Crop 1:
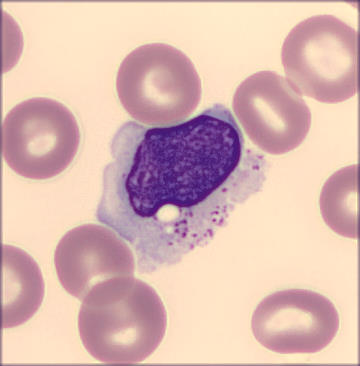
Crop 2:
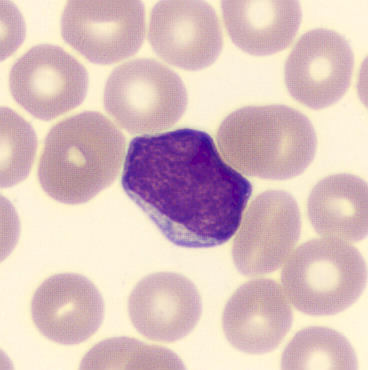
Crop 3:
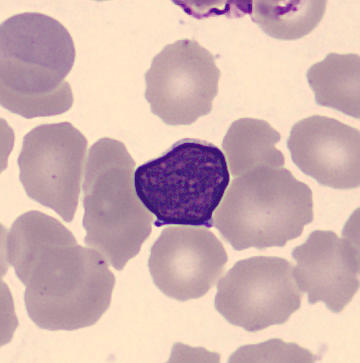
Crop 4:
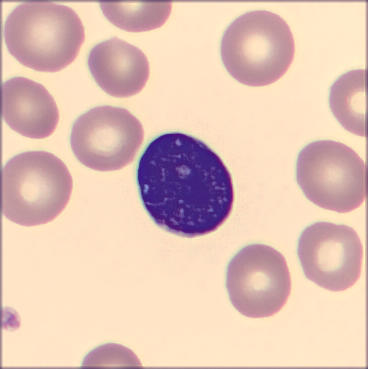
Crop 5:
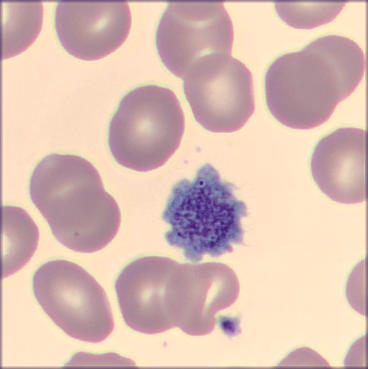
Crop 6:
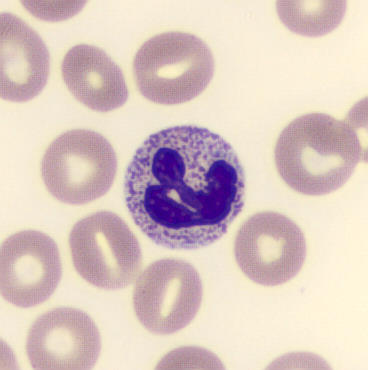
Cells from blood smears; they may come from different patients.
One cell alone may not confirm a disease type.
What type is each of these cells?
Crop 1: large granular lymphocyte
Crop 2: follicular lymphoma cell
Crop 3: follicular lymphoma cell
Crop 4: lymphoblast
Crop 5: giant platelet
Crop 6: neutrophil